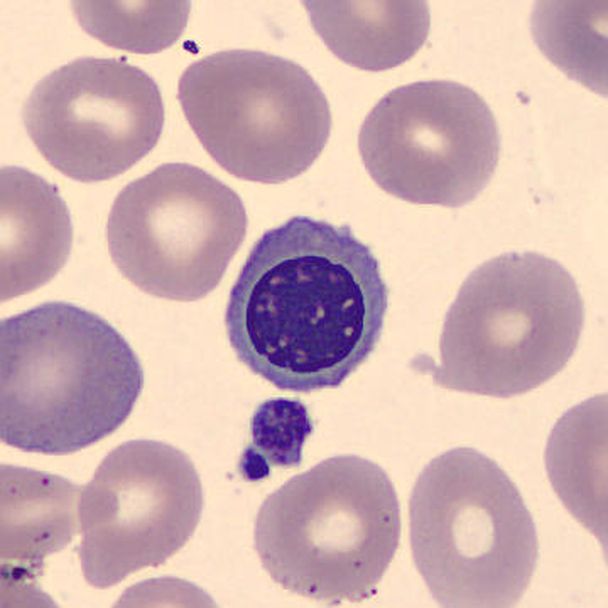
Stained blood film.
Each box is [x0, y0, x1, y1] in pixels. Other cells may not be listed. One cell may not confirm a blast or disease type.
[225, 213, 390, 393]: erythroblast